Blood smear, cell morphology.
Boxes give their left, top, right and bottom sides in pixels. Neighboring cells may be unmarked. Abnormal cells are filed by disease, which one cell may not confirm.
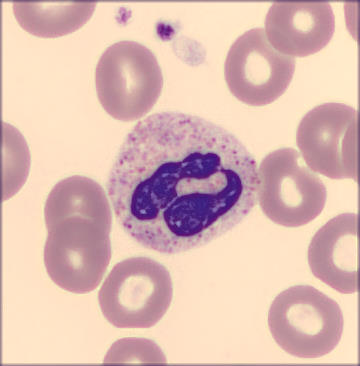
left=106, top=109, right=260, bottom=257: neutrophil